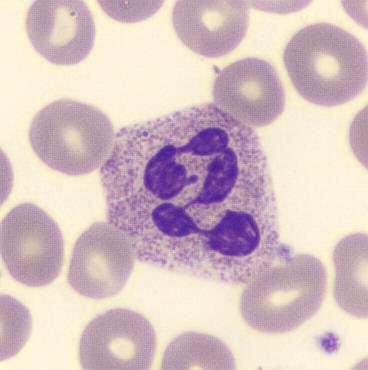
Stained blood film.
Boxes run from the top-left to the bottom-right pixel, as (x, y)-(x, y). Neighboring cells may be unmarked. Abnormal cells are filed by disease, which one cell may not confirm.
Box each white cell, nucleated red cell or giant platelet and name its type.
Neutrophil: (98, 100)-(282, 287)